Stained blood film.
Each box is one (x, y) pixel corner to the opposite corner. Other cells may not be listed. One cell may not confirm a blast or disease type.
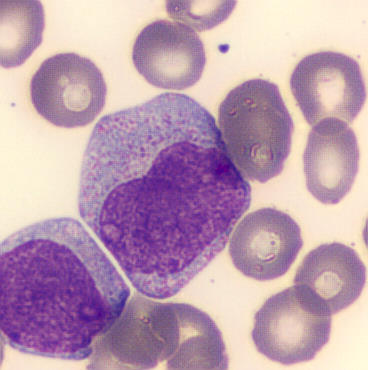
Monoblast: (1, 193) to (117, 370)
Monoblast: (108, 74) to (283, 283)